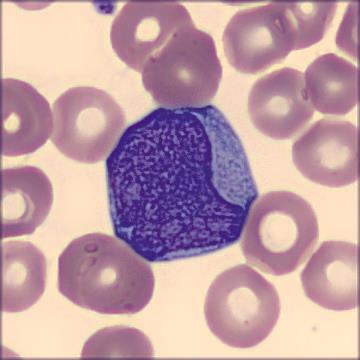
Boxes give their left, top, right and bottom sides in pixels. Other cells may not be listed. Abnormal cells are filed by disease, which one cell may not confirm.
Blood smear, cell morphology.
Myeloblast: left=103, top=102, right=259, bottom=262